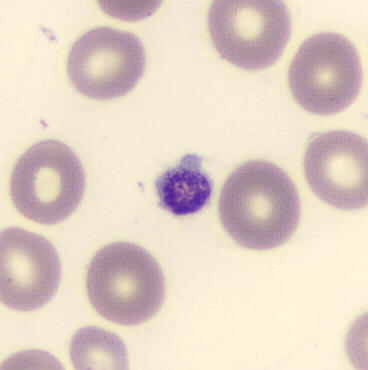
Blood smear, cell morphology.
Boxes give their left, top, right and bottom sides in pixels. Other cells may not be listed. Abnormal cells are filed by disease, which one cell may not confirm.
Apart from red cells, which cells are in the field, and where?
Giant platelet: left=153, top=147, right=216, bottom=219